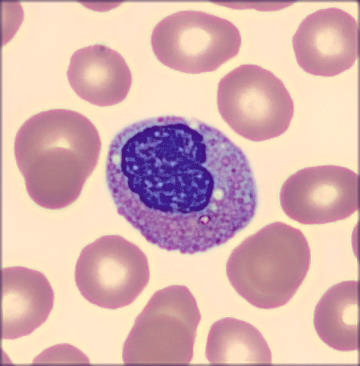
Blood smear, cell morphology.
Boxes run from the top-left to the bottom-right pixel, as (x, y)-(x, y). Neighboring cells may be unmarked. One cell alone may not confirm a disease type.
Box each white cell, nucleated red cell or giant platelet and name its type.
Eosinophil: (102, 113)-(258, 257)